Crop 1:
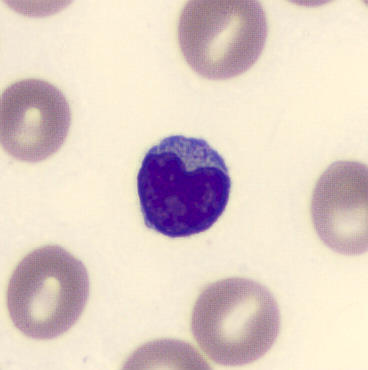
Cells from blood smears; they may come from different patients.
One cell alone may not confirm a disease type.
Lymphocyte.
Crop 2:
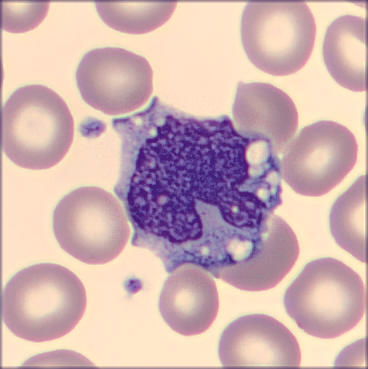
Monocyte.
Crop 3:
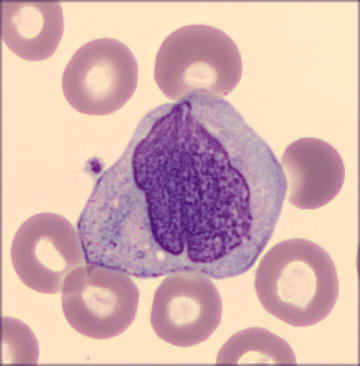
Monocyte.
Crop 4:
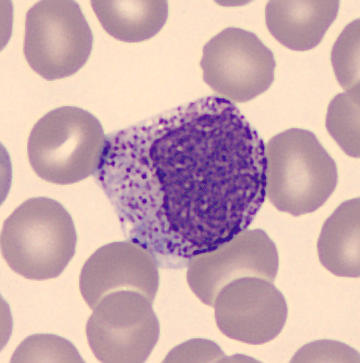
Myelocyte.